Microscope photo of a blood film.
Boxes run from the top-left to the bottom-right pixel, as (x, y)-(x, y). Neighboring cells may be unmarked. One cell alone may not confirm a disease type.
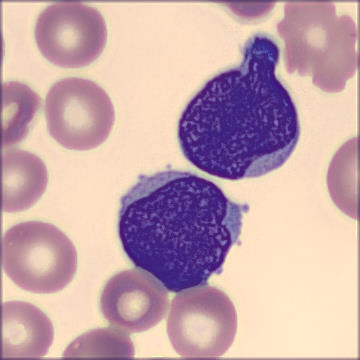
Undifferentiated blast: (115, 168)-(245, 291)
Undifferentiated blast: (176, 39)-(302, 182)